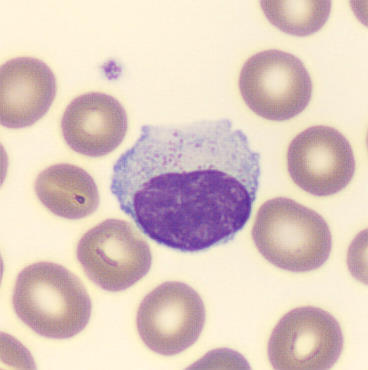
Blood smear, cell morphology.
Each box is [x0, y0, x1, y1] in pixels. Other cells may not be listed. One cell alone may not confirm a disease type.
Large granular lymphocyte: [109, 117, 263, 256]